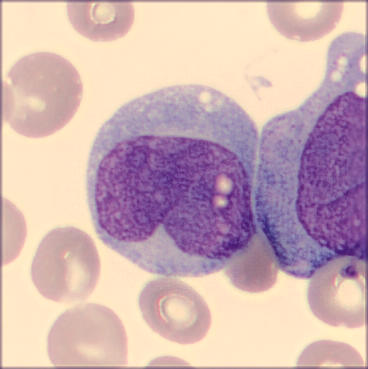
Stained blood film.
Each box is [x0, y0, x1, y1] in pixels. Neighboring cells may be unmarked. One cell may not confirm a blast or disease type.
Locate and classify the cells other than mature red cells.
Monoblast: [84, 82, 259, 279]
Monoblast: [253, 29, 368, 275]